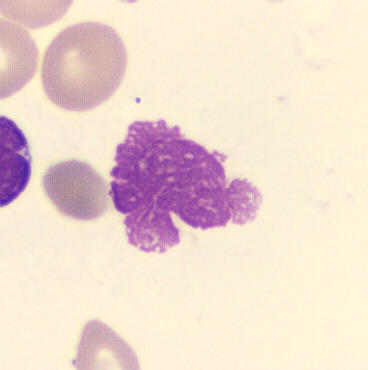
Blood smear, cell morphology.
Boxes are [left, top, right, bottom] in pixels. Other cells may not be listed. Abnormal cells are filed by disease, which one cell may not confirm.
Lysed cell: [107, 107, 286, 252]